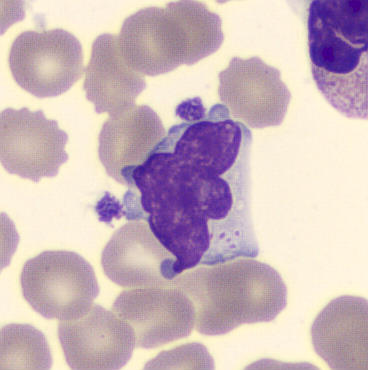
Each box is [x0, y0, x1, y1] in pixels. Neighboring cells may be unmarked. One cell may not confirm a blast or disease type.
Stained blood film.
Large granular lymphocyte: [124, 97, 262, 275]